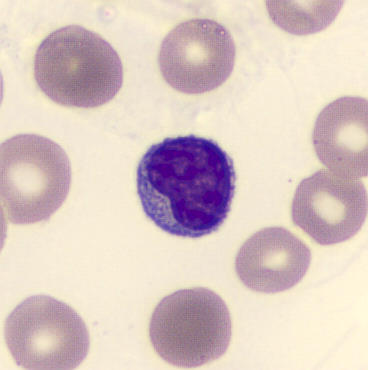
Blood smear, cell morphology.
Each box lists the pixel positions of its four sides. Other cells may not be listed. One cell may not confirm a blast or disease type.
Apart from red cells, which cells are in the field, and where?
Lymphocyte: left=133, top=133, right=239, bottom=241